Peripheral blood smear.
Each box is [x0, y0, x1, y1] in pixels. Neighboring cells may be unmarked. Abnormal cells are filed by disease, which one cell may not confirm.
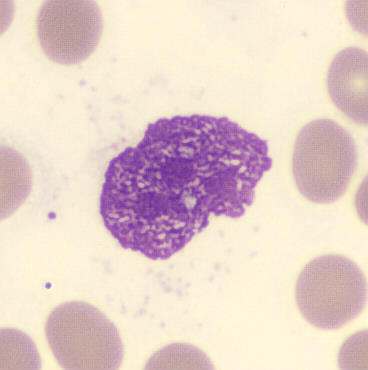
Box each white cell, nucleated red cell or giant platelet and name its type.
Lysed cell: [94, 110, 270, 263]